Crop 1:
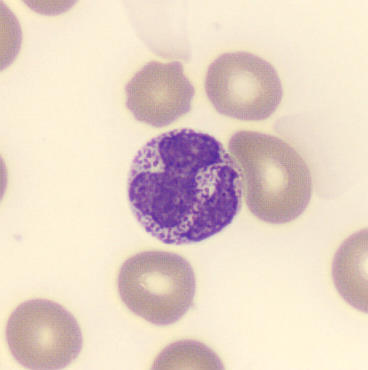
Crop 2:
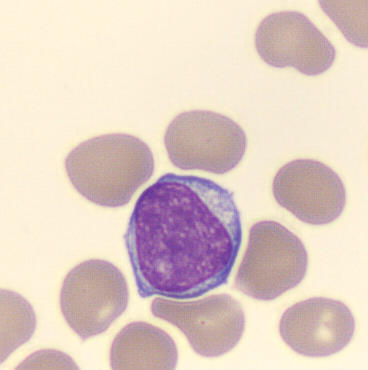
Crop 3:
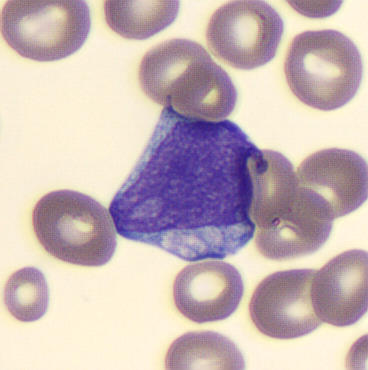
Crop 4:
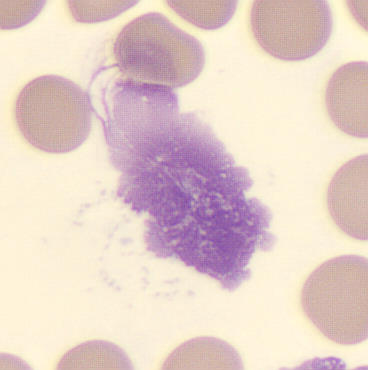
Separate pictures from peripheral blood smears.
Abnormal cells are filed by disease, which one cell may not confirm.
Crop 1: basophil
Crop 2: large granular lymphocyte
Crop 3: myeloblast
Crop 4: lysed cell